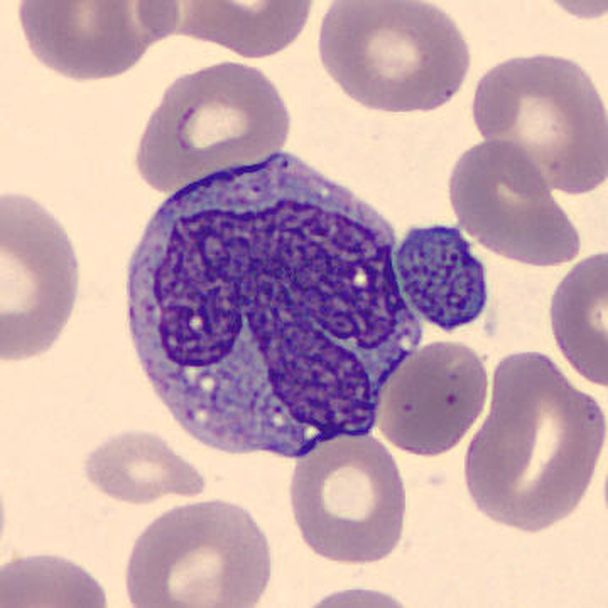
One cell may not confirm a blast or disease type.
Microscope photo of a blood film.
Monocyte.